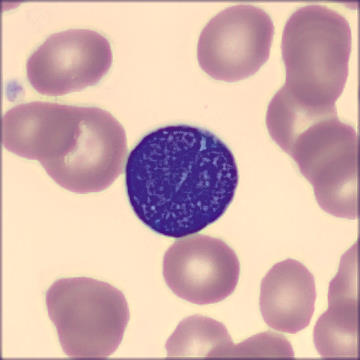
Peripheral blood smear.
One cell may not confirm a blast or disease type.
The cell is an undifferentiated blast.